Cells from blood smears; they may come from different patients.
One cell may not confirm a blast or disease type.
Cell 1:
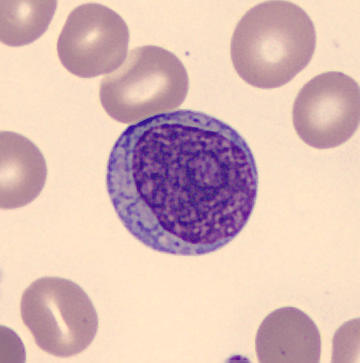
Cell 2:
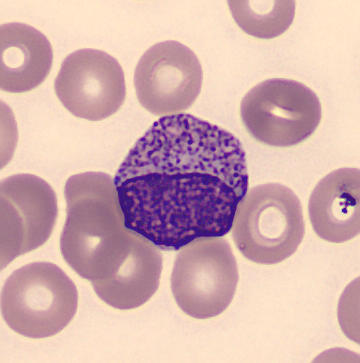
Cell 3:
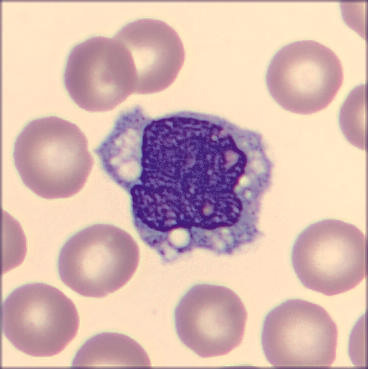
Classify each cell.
Cell 1: lymphoblast
Cell 2: myelocyte
Cell 3: monocyte